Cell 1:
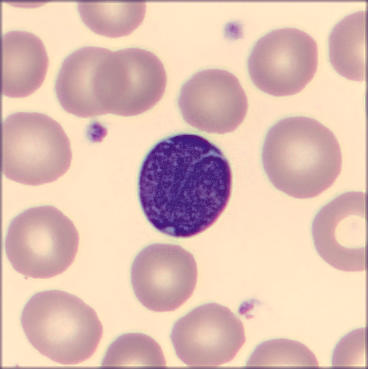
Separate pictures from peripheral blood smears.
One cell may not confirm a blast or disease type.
Follicular lymphoma cell.
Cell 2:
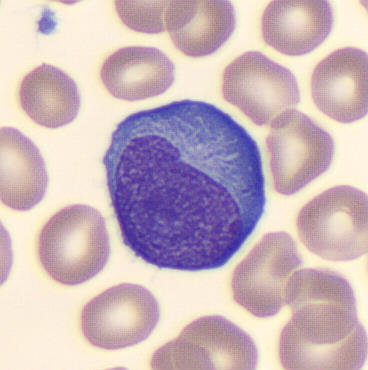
Hyperbasophilic/activated lymphocyte.
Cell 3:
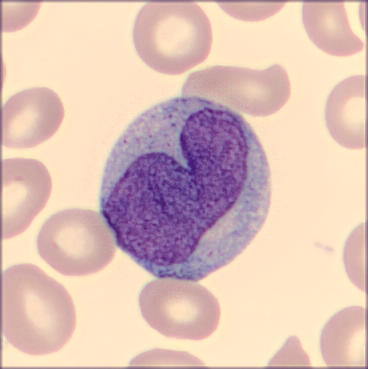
Monoblast.
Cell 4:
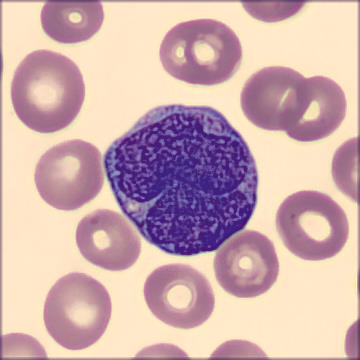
Acute promyelocytic leukemia (AML-M3) cell.
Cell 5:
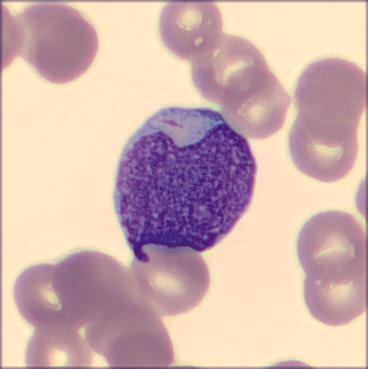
Myeloblast.
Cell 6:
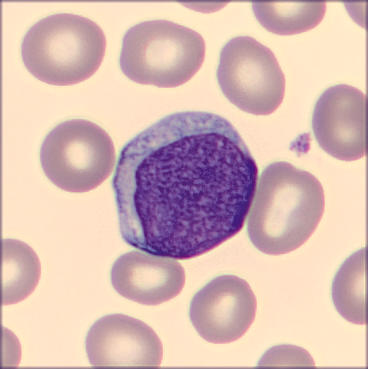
Myeloblast.